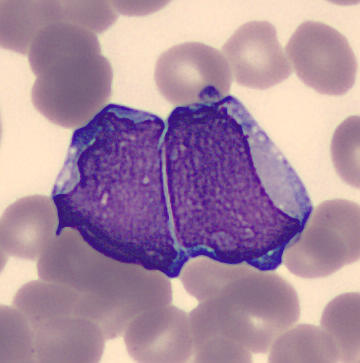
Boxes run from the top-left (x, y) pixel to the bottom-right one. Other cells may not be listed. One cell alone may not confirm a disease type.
Blood smear, cell morphology.
Undifferentiated blast: (45, 97) to (182, 338)
Undifferentiated blast: (162, 89) to (310, 271)